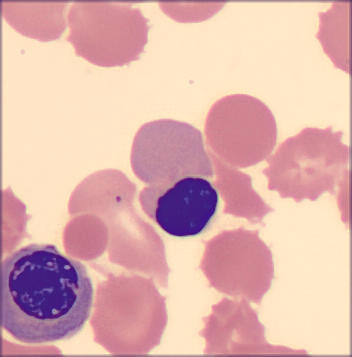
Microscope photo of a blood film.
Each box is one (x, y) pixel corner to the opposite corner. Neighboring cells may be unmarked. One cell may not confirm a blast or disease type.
(0, 241) to (94, 343): erythroblast
(138, 176) to (218, 237): erythroblast